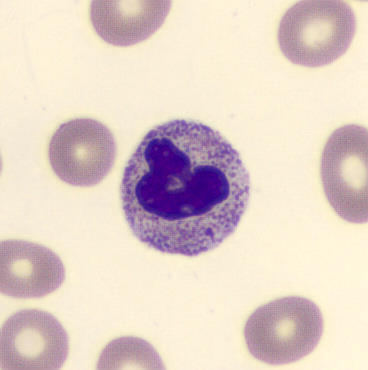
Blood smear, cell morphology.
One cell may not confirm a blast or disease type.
Cell type: neutrophil.